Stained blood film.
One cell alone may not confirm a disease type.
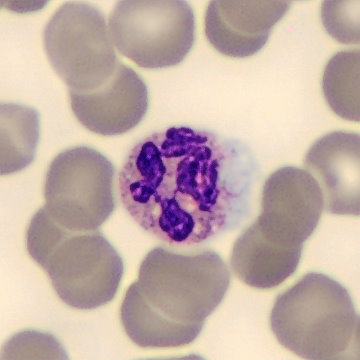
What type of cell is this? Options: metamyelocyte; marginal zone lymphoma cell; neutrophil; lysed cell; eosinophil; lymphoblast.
Neutrophil.